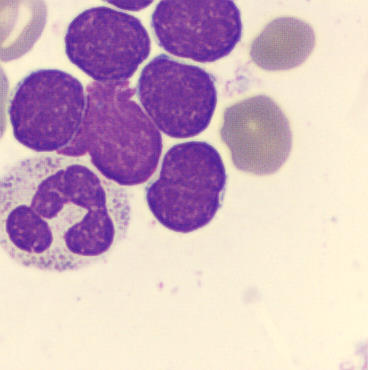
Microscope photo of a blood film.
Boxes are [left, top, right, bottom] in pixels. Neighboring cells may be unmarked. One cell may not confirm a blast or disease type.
Follicular lymphoma cell: [6, 64, 124, 185]
Follicular lymphoma cell: [46, 1, 116, 66]
Follicular lymphoma cell: [132, 47, 229, 122]
Follicular lymphoma cell: [143, 6, 264, 62]
Follicular lymphoma cell: [144, 137, 230, 233]
5 cells are marked: follicular lymphoma cell (5).